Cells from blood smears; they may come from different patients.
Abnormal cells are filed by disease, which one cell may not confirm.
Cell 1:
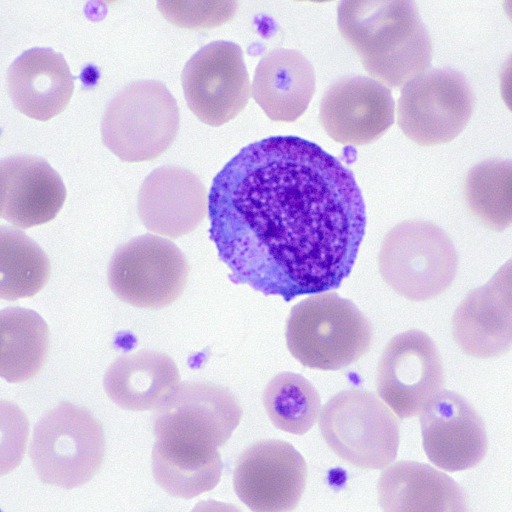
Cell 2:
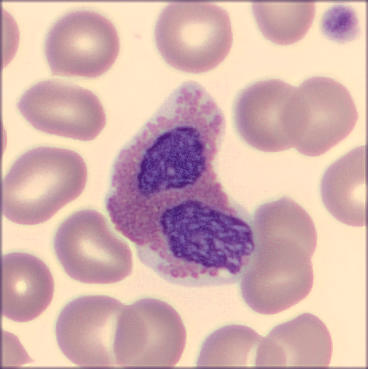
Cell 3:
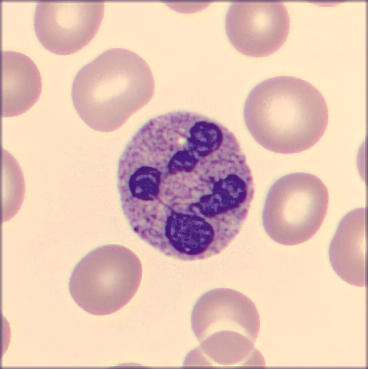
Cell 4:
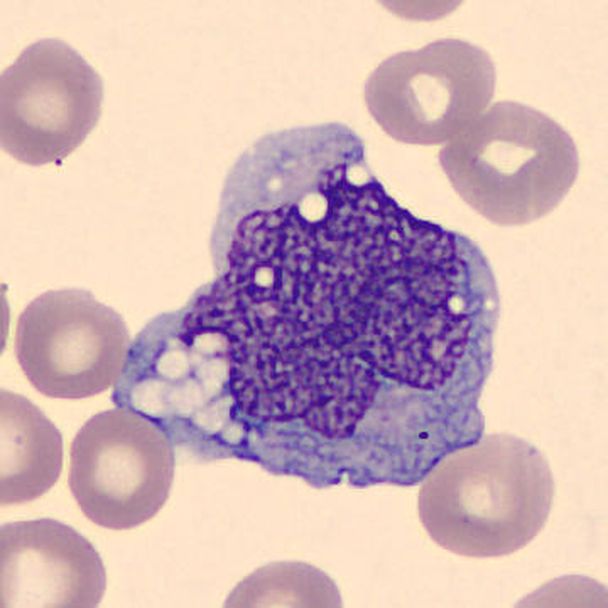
Cell 1: promyelocyte
Cell 2: eosinophil
Cell 3: neutrophil
Cell 4: monocyte